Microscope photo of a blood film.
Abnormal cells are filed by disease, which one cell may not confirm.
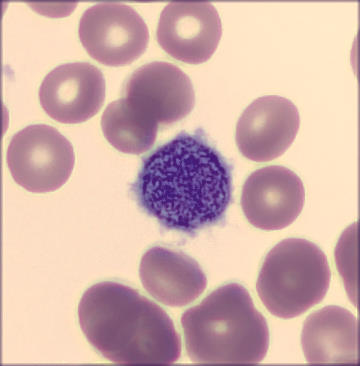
Giant platelet.